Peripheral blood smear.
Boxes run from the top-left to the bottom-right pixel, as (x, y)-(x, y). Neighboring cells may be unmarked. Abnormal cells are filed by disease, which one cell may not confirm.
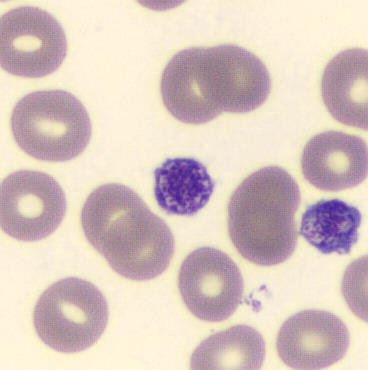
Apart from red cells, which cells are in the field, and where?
Giant platelet: (149, 142)-(222, 217)
Giant platelet: (298, 197)-(362, 258)